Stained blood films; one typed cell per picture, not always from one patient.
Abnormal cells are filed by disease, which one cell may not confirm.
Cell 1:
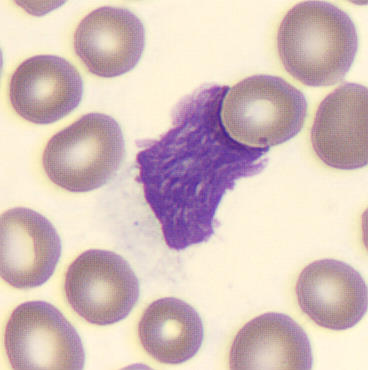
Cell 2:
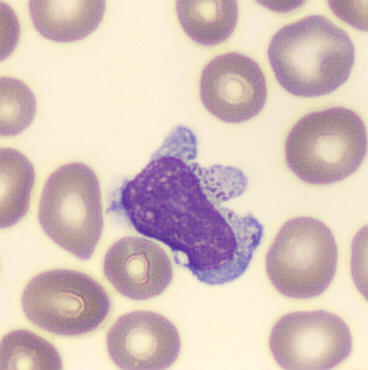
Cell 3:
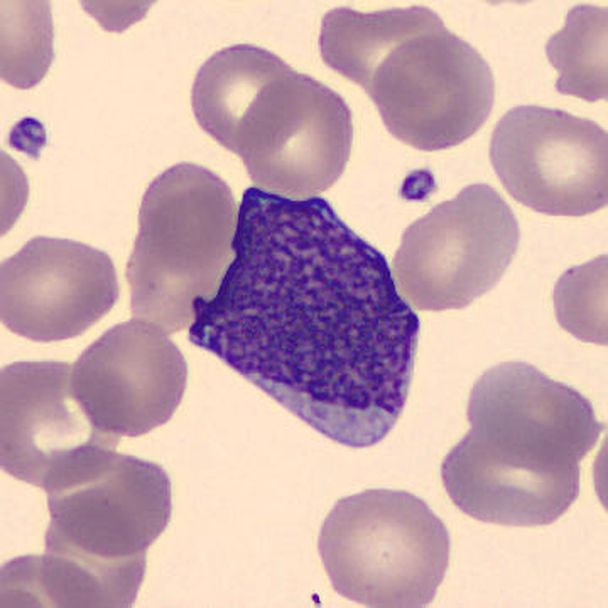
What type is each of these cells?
Cell 1: lysed cell
Cell 2: large granular lymphocyte
Cell 3: myeloblast